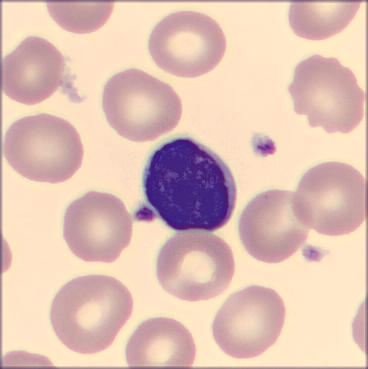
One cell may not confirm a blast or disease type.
Stained blood film.
Cell type: chronic lymphocytic leukemia cell.